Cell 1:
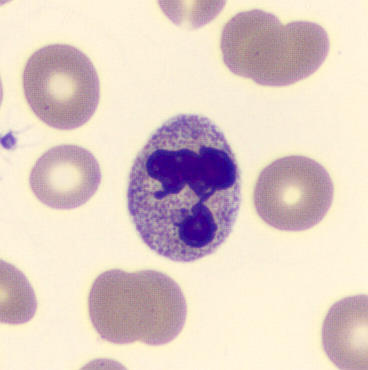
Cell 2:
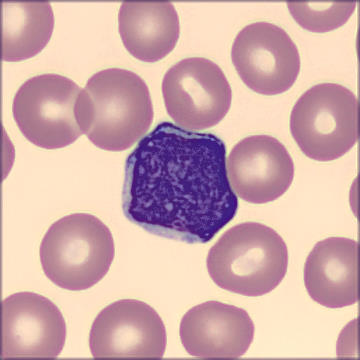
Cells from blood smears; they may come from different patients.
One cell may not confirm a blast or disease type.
Cell 1: neutrophil
Cell 2: chronic lymphocytic leukemia cell